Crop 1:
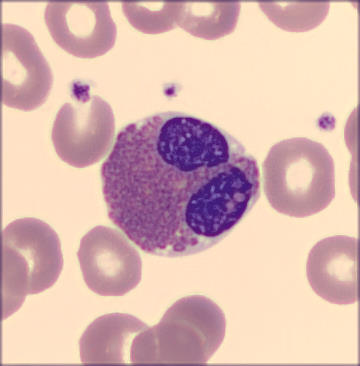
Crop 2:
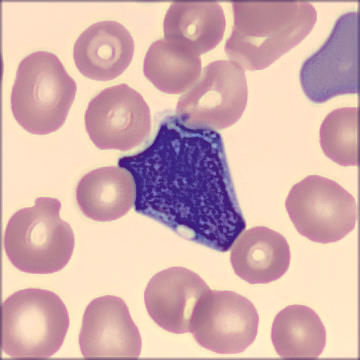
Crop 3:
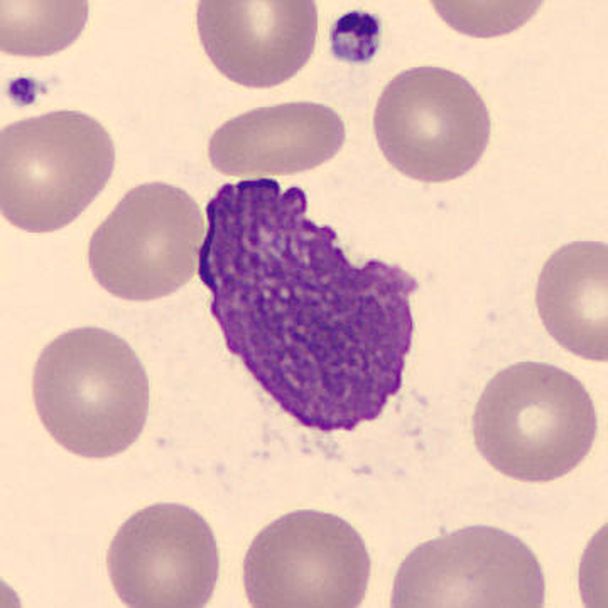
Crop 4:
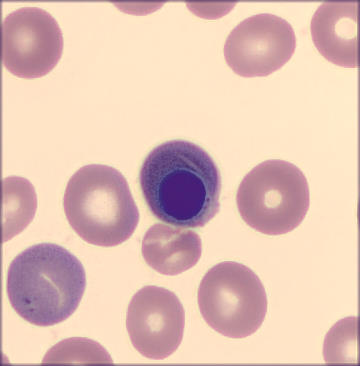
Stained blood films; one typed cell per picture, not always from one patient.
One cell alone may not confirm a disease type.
Crop 1: eosinophil
Crop 2: lymphoblast
Crop 3: lysed cell
Crop 4: erythroblast